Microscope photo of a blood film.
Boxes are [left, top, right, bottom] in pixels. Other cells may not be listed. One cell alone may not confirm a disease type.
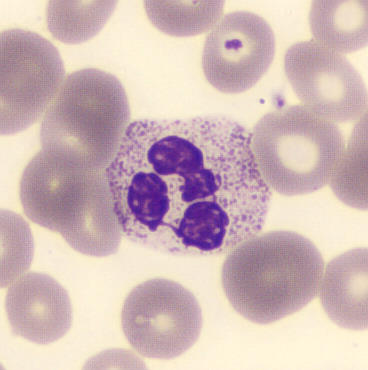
[104, 112, 271, 260]: neutrophil